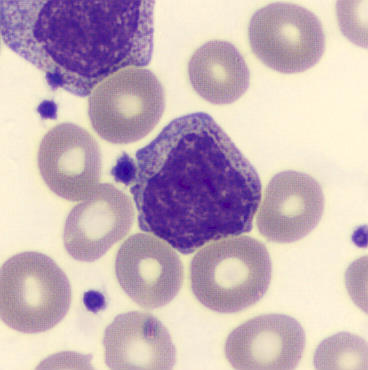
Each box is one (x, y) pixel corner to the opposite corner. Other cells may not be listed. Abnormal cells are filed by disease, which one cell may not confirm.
Blood smear, cell morphology.
Myelocyte: (128, 109) to (263, 255)